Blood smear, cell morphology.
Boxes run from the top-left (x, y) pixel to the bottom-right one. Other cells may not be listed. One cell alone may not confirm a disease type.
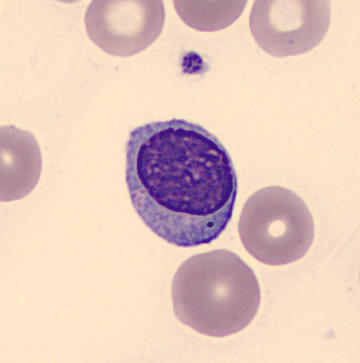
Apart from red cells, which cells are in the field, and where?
Chronic lymphocytic leukemia cell: (123, 116) to (238, 247)